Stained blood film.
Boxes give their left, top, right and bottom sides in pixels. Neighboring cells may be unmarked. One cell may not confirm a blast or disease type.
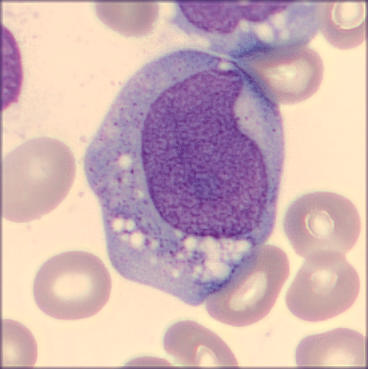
left=85, top=40, right=287, bottom=309: monoblast